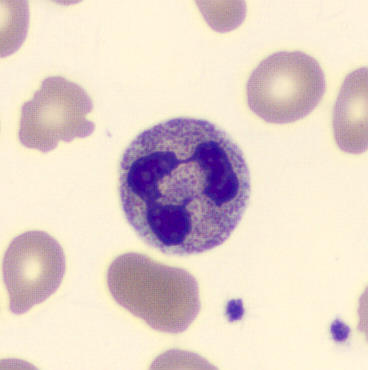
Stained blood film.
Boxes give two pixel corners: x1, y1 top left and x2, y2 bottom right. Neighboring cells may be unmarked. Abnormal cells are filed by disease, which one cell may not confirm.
Neutrophil: x1=115 y1=113 x2=255 y2=261